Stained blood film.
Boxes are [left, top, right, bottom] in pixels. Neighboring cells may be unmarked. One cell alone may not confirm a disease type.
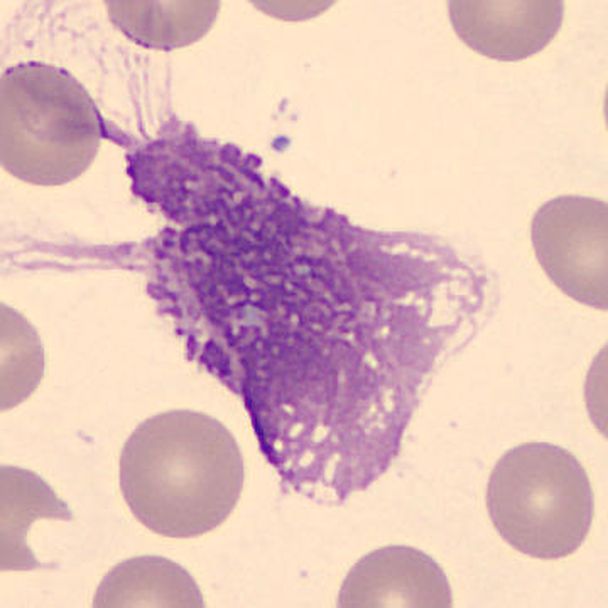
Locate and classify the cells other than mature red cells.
Lysed cell: [122, 122, 473, 503]